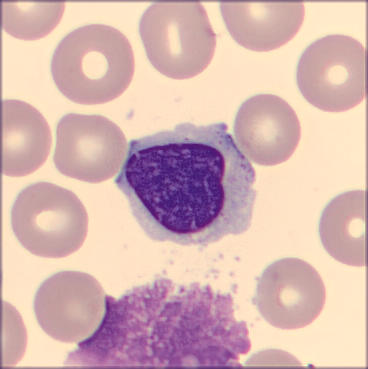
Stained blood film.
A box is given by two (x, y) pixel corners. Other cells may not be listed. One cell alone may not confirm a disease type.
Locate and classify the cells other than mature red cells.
Lysed cell: (54, 263)-(282, 369)
Chronic lymphocytic leukemia cell: (119, 119)-(257, 248)